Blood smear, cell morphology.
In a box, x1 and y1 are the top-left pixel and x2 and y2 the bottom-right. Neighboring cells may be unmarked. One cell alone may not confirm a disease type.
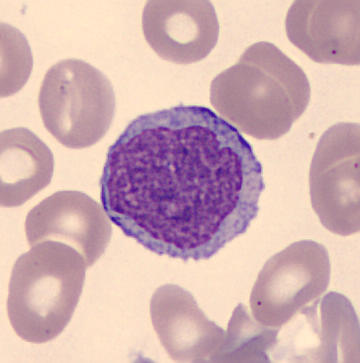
x1=97 y1=103 x2=265 y2=262: mantle cell lymphoma cell